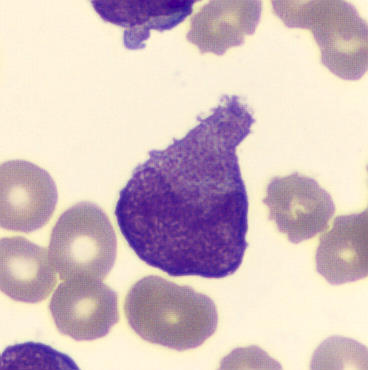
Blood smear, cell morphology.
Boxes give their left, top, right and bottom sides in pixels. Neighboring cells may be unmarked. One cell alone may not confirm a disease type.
Acute promyelocytic leukemia (AML-M3) cell: left=112, top=98, right=256, bottom=280